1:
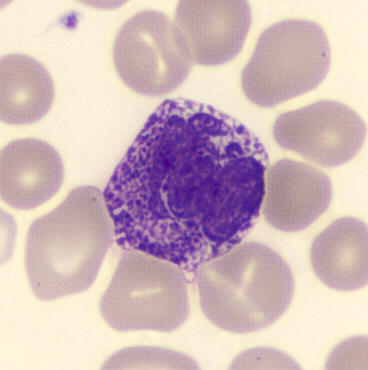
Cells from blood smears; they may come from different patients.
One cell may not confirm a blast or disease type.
Neutrophil.
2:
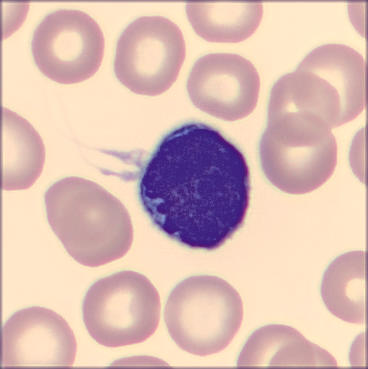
Sézary cell.